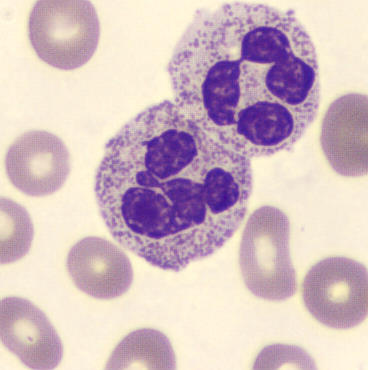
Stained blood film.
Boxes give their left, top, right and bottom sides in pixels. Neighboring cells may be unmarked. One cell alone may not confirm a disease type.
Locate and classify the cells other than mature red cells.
Neutrophil: left=91, top=100, right=255, bottom=273
Neutrophil: left=166, top=0, right=323, bottom=162